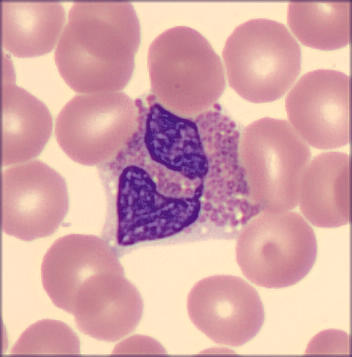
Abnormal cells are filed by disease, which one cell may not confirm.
Stained blood film.
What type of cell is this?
This is an eosinophil.